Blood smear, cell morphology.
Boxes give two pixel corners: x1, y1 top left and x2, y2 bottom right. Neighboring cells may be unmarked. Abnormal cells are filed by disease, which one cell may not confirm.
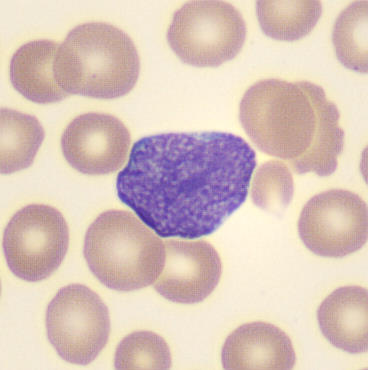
Undifferentiated blast: x1=114 y1=121 x2=260 y2=240